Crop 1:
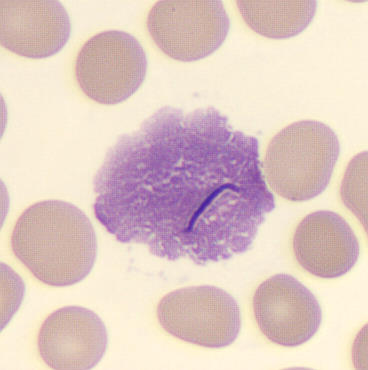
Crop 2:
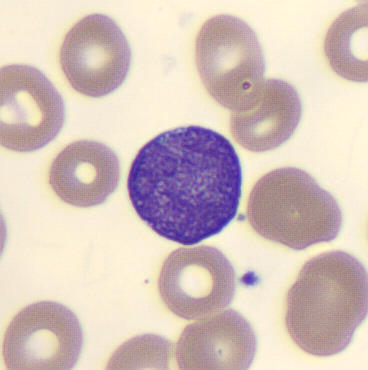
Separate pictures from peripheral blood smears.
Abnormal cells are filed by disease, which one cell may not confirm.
Crop 1: lysed cell
Crop 2: undifferentiated blast